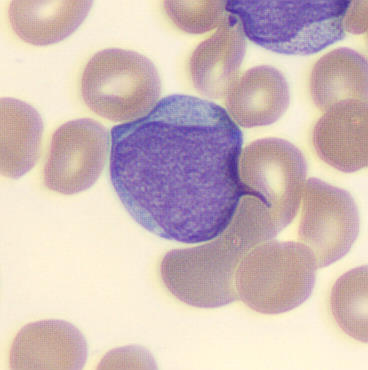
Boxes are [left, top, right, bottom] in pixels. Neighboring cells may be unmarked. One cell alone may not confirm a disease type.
Blood smear, cell morphology.
[104, 91, 247, 246]: myeloblast